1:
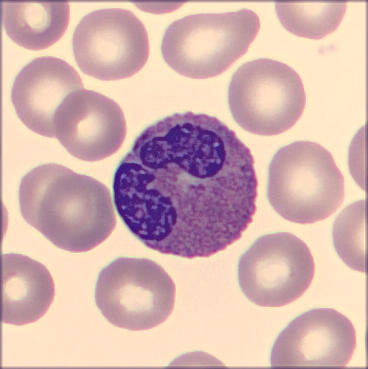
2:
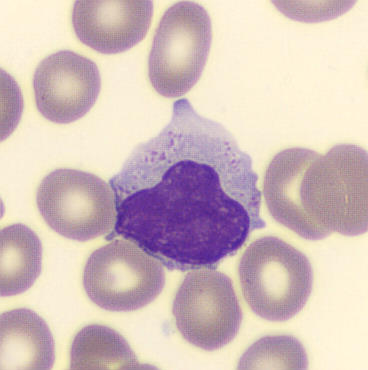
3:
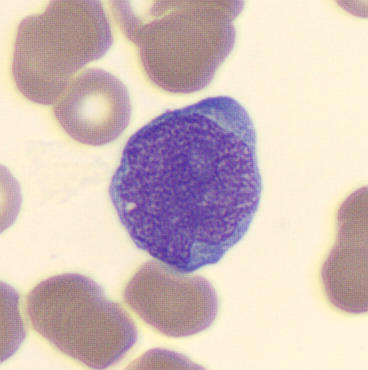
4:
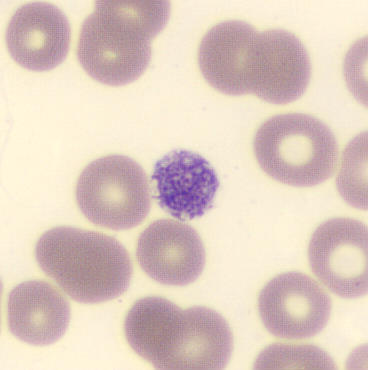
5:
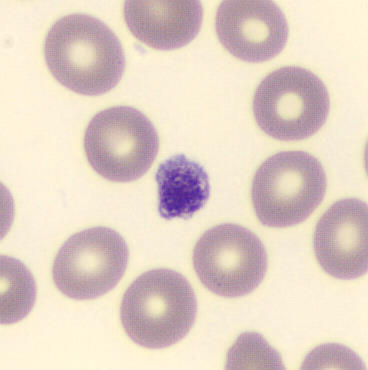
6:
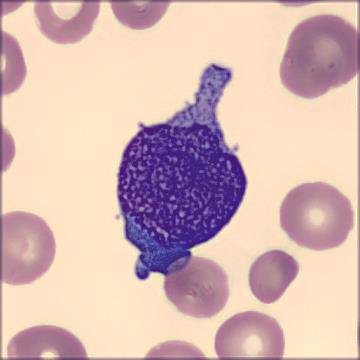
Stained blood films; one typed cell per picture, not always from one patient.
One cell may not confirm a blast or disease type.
1: eosinophil
2: large granular lymphocyte
3: undifferentiated blast
4: giant platelet
5: giant platelet
6: undifferentiated blast